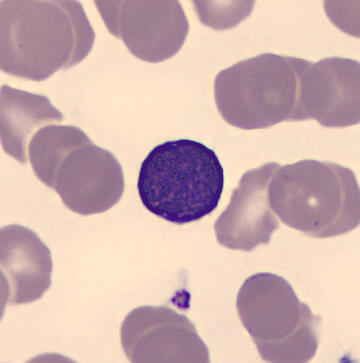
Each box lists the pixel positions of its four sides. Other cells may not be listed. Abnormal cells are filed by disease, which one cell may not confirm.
Blood smear, cell morphology.
Lymphocyte: left=135, top=135, right=225, bottom=224